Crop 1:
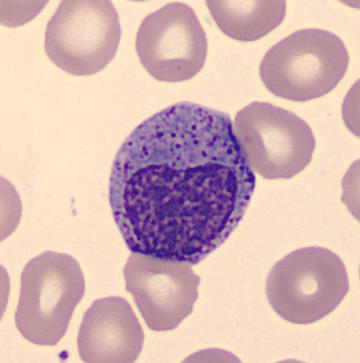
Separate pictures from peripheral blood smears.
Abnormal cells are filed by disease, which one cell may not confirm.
Promyelocyte.
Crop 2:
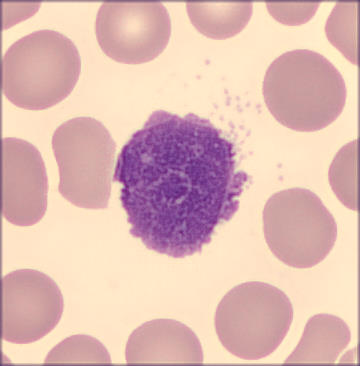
Lysed cell.
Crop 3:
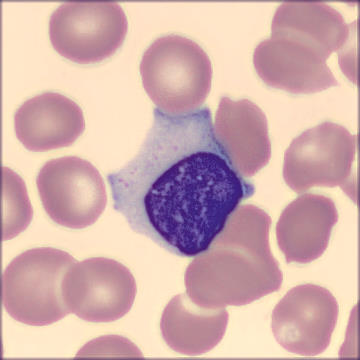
Large granular lymphocyte.